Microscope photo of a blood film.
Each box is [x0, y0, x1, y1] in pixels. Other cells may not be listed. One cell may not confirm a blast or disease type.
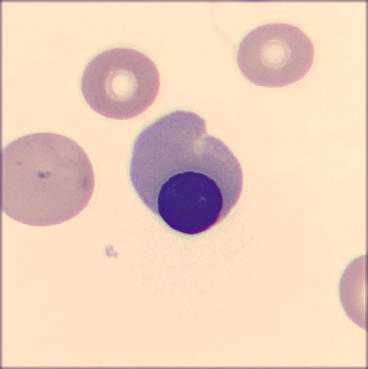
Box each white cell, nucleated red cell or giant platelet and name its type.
Erythroblast: [128, 109, 242, 236]